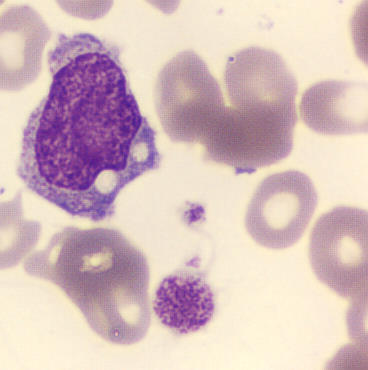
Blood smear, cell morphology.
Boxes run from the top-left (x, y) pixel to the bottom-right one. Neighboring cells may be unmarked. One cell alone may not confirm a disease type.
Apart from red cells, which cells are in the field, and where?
Monocyte: (15, 33) to (159, 221)